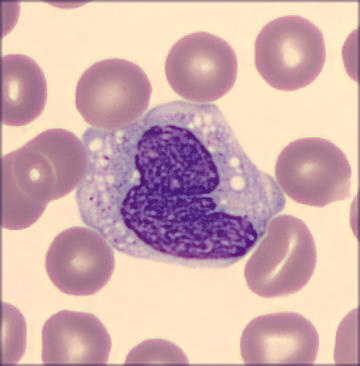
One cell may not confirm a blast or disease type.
Stained blood film.
This is a monocyte.